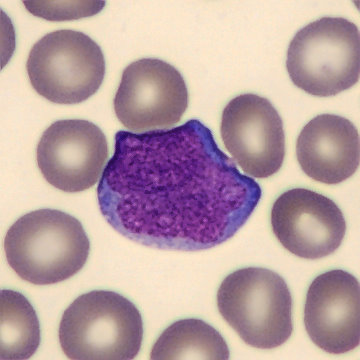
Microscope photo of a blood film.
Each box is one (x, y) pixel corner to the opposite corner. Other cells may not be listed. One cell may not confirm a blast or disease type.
Undifferentiated blast: (93, 117) to (260, 254)